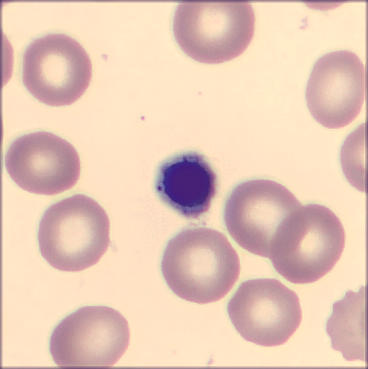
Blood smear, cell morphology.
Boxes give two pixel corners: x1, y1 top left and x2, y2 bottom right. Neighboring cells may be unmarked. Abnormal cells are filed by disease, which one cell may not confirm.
Erythroblast: x1=153 y1=149 x2=216 y2=219